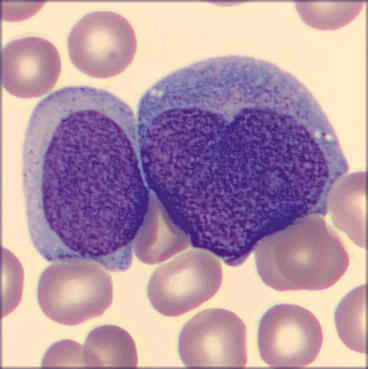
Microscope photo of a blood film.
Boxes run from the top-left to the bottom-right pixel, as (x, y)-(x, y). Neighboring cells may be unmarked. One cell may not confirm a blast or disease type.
Monoblast: (20, 84)-(150, 274)
Monoblast: (137, 53)-(344, 265)